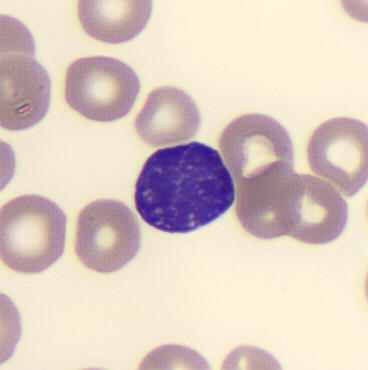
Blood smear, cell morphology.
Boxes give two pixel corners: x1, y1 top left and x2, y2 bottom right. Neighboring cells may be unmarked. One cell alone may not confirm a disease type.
x1=133 y1=139 x2=235 y2=235: lymphoblast